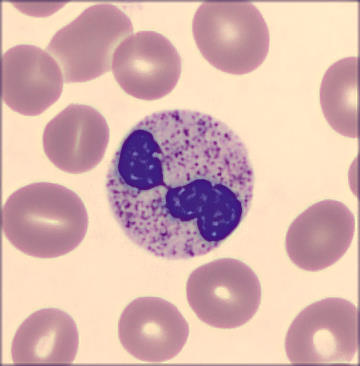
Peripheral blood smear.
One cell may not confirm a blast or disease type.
This is a neutrophil.